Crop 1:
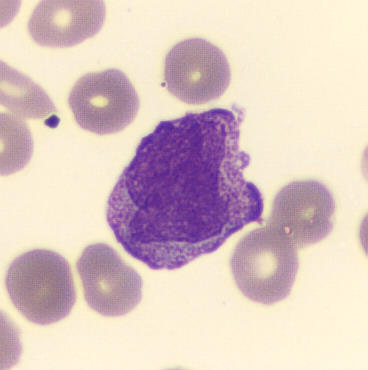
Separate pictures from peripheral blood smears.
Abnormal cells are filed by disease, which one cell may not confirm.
Acute promyelocytic leukemia (AML-M3) cell.
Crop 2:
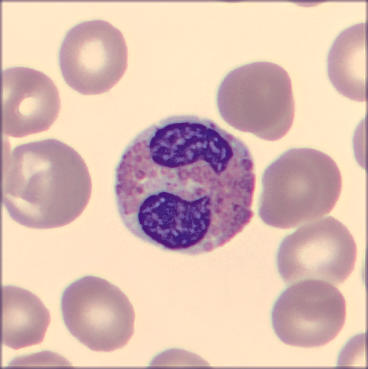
Eosinophil.
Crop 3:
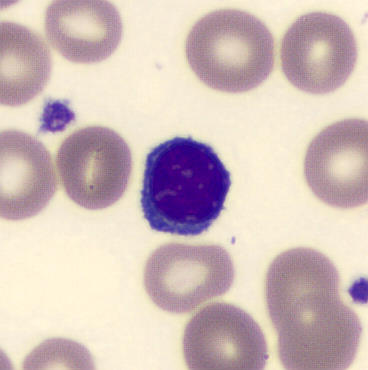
Lymphocyte.
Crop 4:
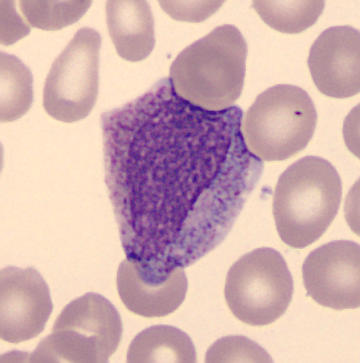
Myelocyte.